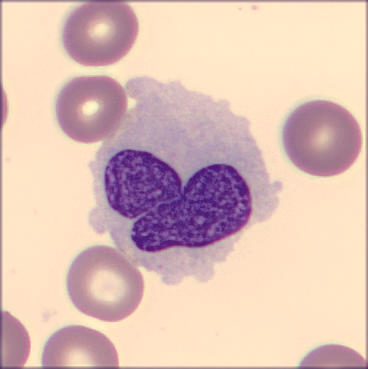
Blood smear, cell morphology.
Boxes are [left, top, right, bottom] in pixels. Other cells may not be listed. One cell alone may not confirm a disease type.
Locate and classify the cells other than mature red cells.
Monocyte: [88, 77, 272, 286]